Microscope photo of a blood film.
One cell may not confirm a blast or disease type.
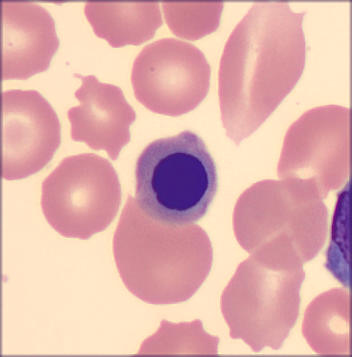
Classified as an erythroblast.